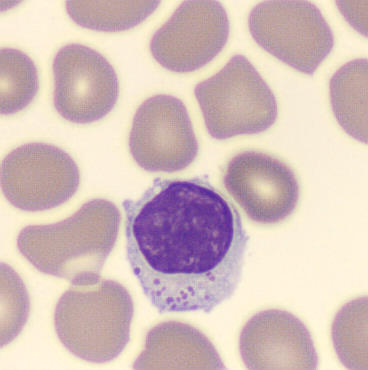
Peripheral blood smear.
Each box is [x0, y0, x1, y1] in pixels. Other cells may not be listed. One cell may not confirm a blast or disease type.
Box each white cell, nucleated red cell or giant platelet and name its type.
Large granular lymphocyte: [124, 175, 249, 317]